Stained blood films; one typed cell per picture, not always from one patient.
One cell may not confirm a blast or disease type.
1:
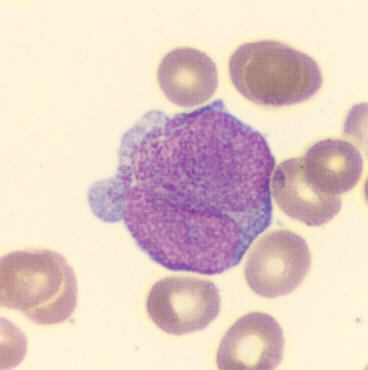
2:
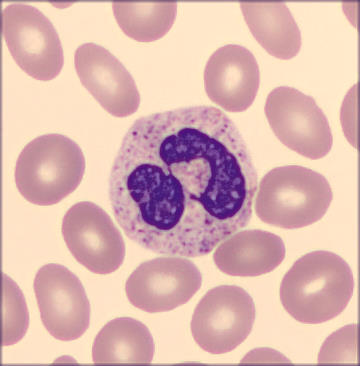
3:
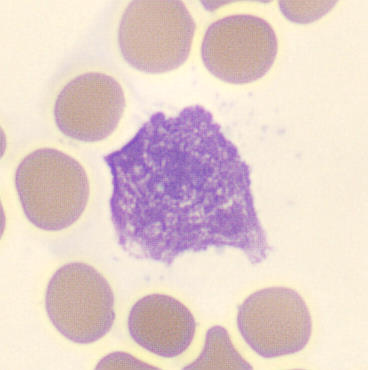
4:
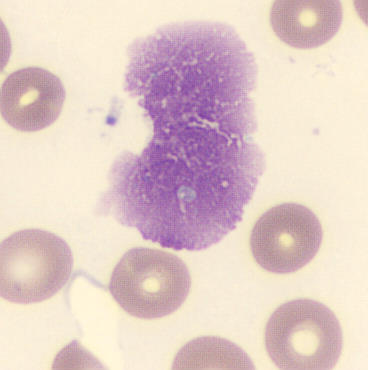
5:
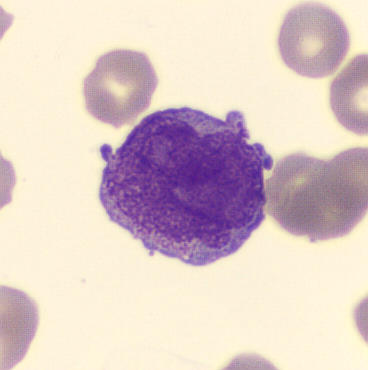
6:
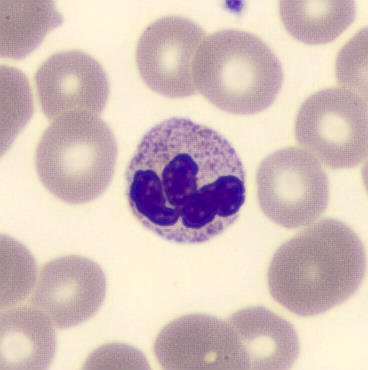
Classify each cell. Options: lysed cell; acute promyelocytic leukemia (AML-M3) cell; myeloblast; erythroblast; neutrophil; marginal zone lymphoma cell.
1: acute promyelocytic leukemia (AML-M3) cell
2: neutrophil
3: lysed cell
4: lysed cell
5: acute promyelocytic leukemia (AML-M3) cell
6: neutrophil